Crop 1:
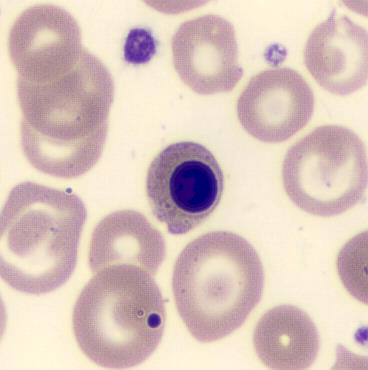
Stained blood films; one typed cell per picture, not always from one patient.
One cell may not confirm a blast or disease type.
Erythroblast.
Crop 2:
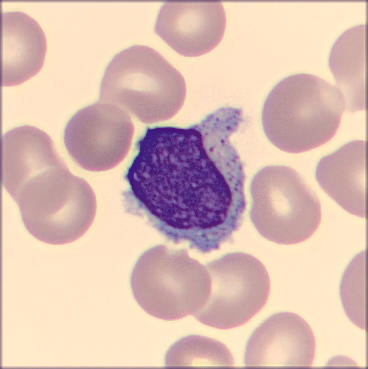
Large granular lymphocyte.